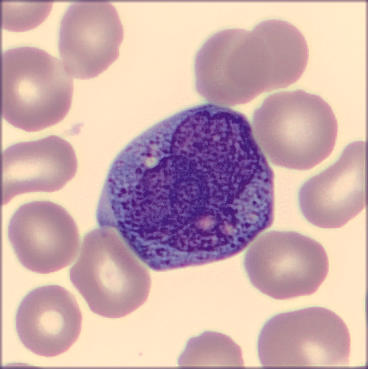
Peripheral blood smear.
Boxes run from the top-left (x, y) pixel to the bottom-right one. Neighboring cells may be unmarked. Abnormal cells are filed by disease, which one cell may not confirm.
Myeloblast: (94, 101) to (275, 272)